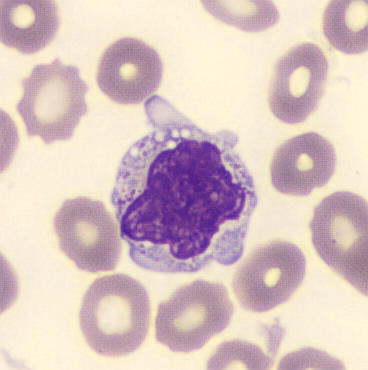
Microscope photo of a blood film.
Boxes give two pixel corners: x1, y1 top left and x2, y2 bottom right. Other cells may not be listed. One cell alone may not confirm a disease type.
Monocyte: x1=106 y1=106 x2=259 y2=277